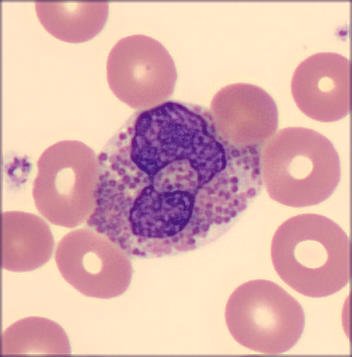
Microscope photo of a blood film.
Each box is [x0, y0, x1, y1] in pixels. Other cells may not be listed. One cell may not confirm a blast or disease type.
Eosinophil: [88, 97, 258, 259]